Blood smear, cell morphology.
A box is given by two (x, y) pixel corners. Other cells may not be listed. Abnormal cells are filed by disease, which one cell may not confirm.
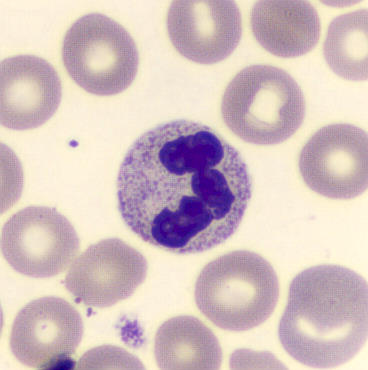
Neutrophil: (112, 117)-(253, 257)